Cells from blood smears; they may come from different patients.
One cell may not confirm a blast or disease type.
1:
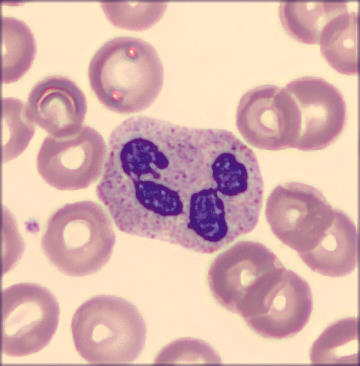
Neutrophil.
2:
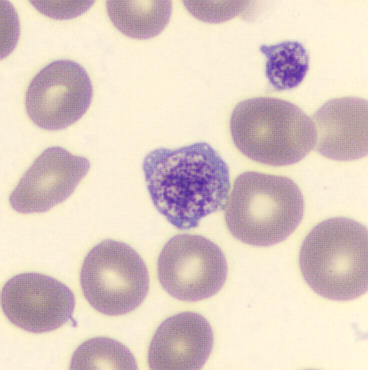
Giant platelet.
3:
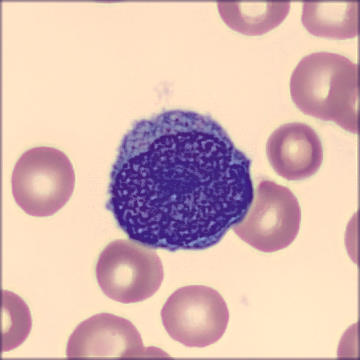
Acute promyelocytic leukemia (AML-M3) cell.
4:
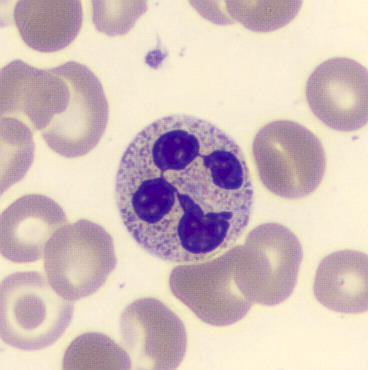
Neutrophil.
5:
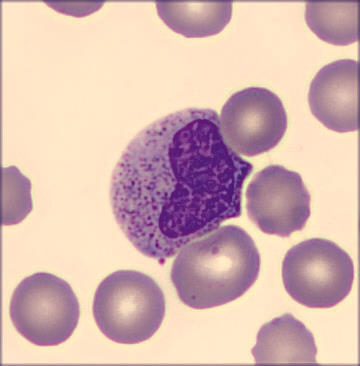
Myelocyte.
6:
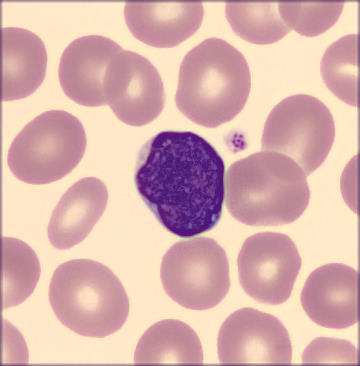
Follicular lymphoma cell.